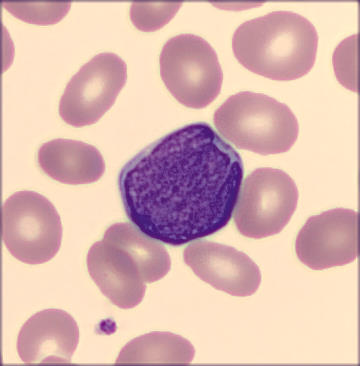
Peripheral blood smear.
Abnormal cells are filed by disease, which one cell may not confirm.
Lymphoblast.